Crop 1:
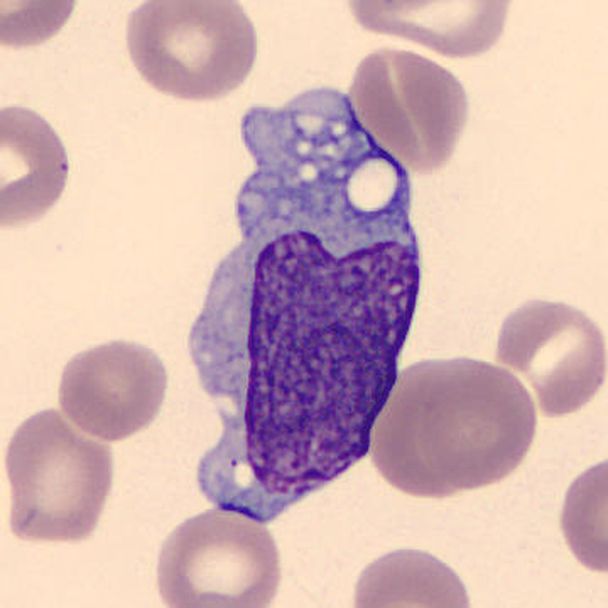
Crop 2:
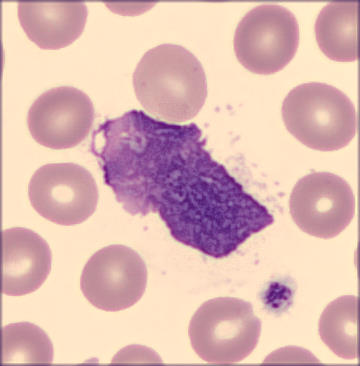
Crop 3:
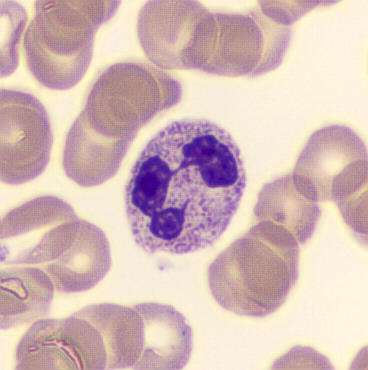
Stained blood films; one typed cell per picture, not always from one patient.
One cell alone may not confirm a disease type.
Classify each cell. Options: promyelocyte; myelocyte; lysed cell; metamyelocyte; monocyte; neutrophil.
Crop 1: monocyte
Crop 2: lysed cell
Crop 3: neutrophil